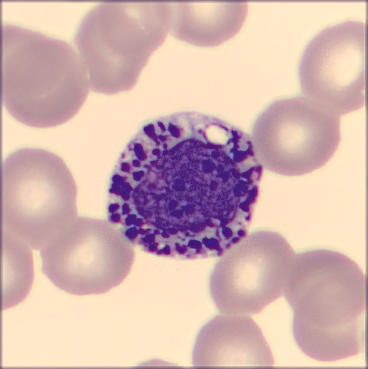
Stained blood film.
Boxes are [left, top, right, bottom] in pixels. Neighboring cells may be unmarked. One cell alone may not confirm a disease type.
Basophil: [105, 107, 262, 260]